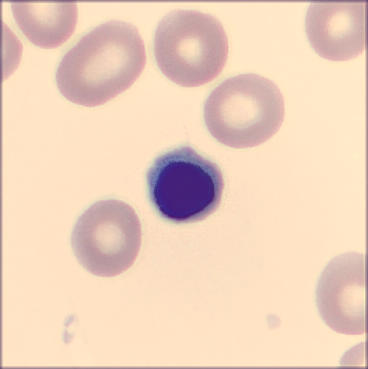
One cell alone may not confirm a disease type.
Peripheral blood smear.
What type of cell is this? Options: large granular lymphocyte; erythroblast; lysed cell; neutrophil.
Erythroblast.